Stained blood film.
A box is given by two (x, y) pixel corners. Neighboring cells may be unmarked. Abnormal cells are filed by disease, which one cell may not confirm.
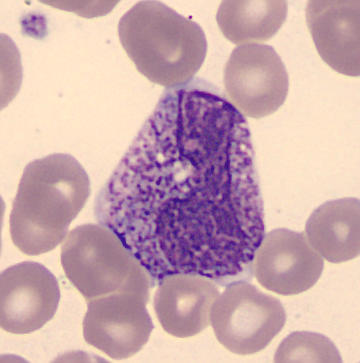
Metamyelocyte: (94, 74)-(268, 285)